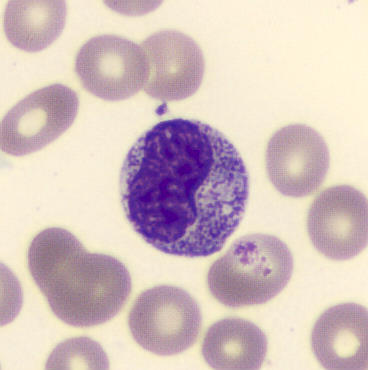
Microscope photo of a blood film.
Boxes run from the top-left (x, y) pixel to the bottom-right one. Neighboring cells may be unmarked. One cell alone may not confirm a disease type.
(116, 116) to (253, 261): metamyelocyte